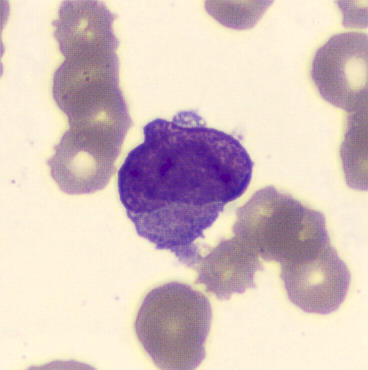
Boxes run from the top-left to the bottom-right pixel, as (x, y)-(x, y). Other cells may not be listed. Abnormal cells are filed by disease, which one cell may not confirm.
Microscope photo of a blood film.
(115, 107)-(254, 270): acute promyelocytic leukemia (AML-M3) cell